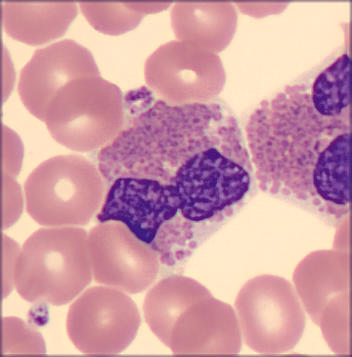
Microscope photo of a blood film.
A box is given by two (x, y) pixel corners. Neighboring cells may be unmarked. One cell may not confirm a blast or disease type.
(95, 84)-(253, 270): eosinophil
(247, 43)-(352, 231): eosinophil